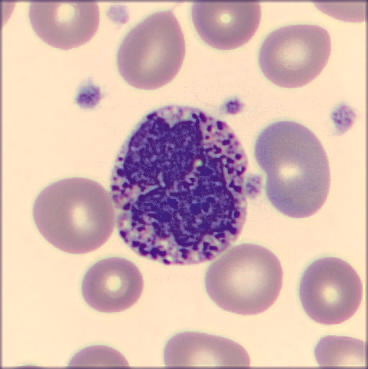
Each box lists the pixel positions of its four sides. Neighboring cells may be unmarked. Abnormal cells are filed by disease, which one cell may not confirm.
Stained blood film.
left=107, top=103, right=247, bottom=268: basophil